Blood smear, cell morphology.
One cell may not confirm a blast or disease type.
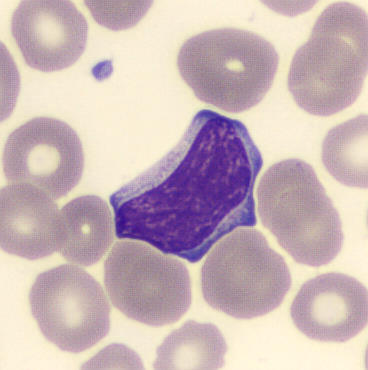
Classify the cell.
Hyperbasophilic/activated lymphocyte.